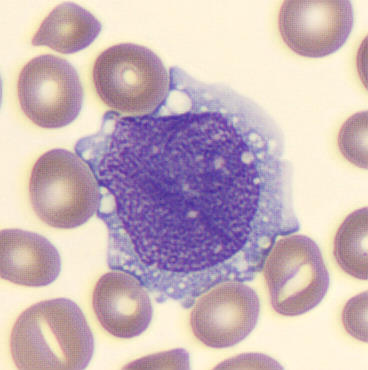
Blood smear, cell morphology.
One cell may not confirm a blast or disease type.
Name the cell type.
Monoblast.